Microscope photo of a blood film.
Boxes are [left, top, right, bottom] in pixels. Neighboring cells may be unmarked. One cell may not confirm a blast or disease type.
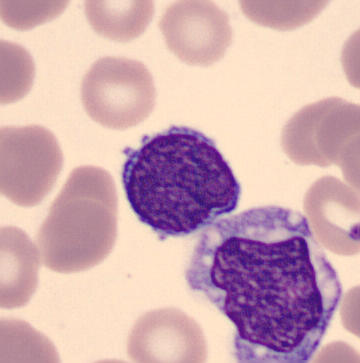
[120, 124, 241, 237]: marginal zone lymphoma cell
[186, 205, 340, 363]: marginal zone lymphoma cell